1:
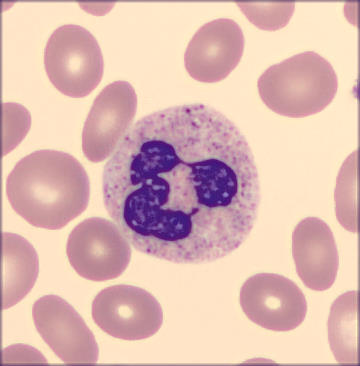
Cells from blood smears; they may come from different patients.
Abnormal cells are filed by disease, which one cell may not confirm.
Neutrophil.
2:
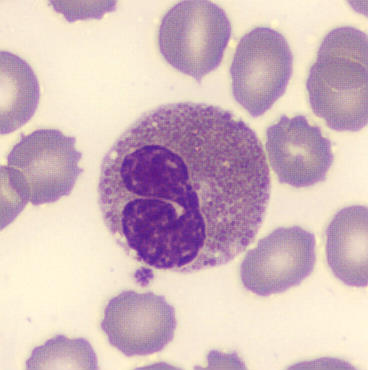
Eosinophil.
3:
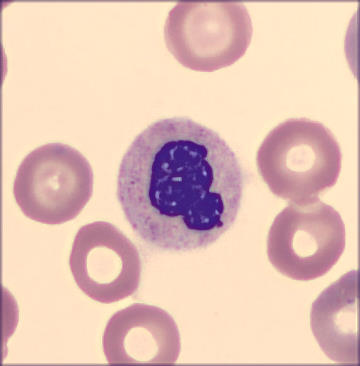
Neutrophil.
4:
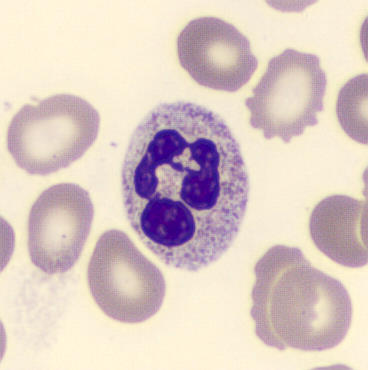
Neutrophil.